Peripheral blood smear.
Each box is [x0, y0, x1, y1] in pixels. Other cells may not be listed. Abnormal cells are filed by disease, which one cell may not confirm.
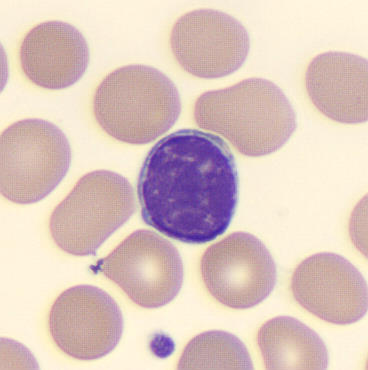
Chronic lymphocytic leukemia cell: [135, 125, 241, 246]